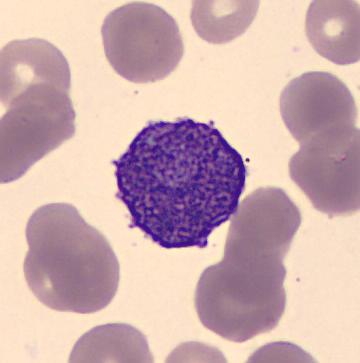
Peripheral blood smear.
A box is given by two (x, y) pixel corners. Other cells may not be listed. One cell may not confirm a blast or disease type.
Acute promyelocytic leukemia (AML-M3) cell: (110, 115)-(247, 251)